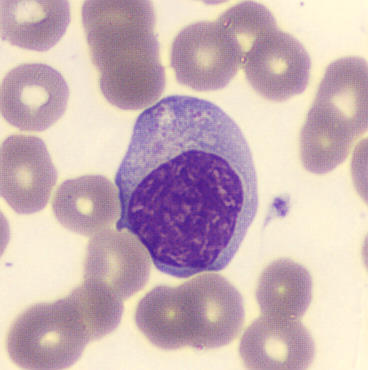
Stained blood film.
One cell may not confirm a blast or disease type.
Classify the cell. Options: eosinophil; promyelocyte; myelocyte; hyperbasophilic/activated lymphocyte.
The cell is a hyperbasophilic/activated lymphocyte.